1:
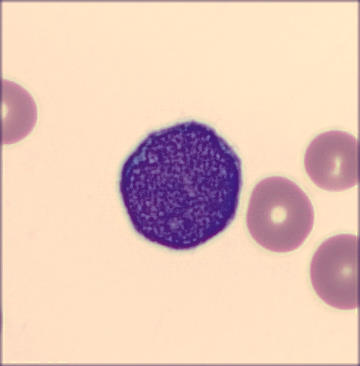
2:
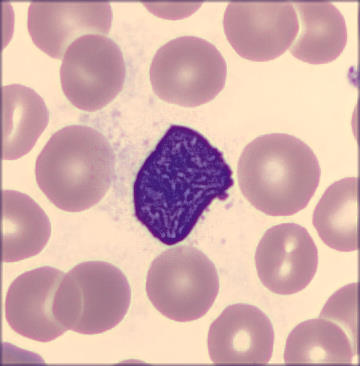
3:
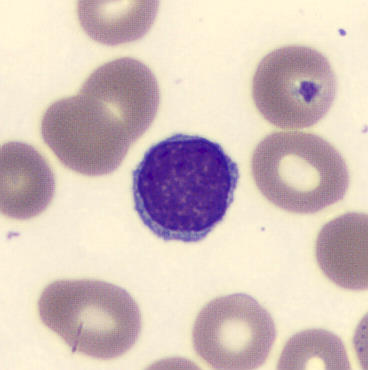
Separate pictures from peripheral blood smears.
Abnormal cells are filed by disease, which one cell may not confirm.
1: lymphoblast
2: lysed cell
3: lymphocyte